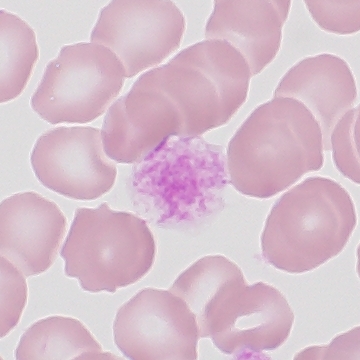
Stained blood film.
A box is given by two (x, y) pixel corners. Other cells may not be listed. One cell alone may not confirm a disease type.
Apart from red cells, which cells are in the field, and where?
Giant platelet: (128, 132)-(230, 233)